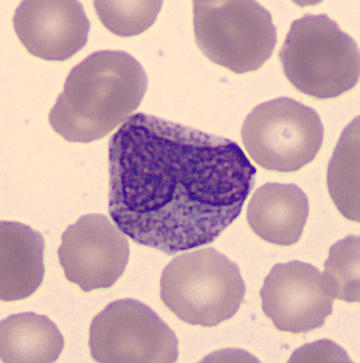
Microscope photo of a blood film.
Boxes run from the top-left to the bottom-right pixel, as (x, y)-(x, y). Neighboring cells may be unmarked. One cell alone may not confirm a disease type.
(104, 112)-(256, 256): metamyelocyte